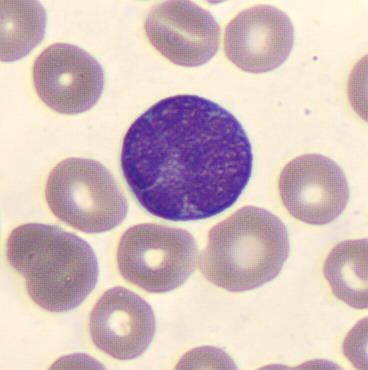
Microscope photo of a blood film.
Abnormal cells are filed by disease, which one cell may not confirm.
Undifferentiated blast.